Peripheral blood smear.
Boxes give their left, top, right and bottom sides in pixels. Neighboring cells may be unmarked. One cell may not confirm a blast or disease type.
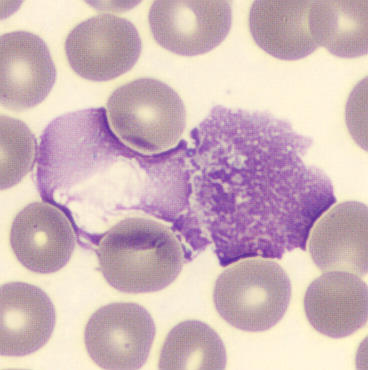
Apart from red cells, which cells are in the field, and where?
Lysed cell: left=41, top=107, right=315, bottom=293